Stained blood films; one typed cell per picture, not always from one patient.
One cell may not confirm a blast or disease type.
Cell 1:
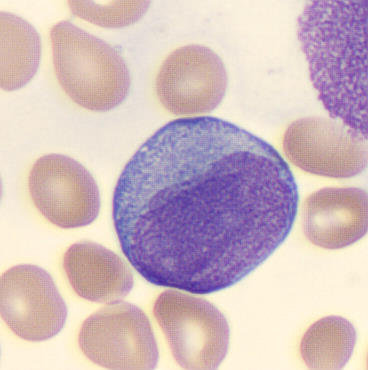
Myeloblast.
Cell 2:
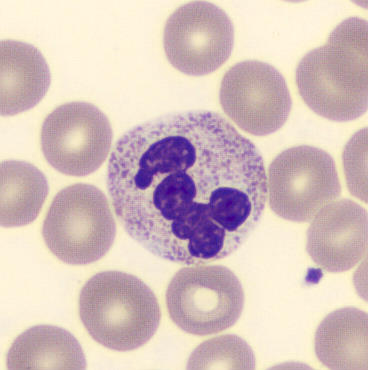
Neutrophil.
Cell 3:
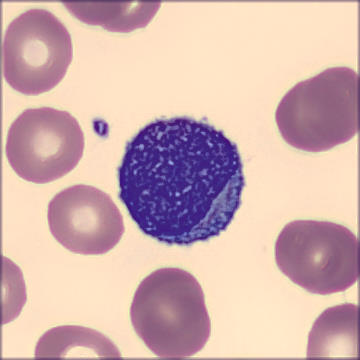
Myeloblast.
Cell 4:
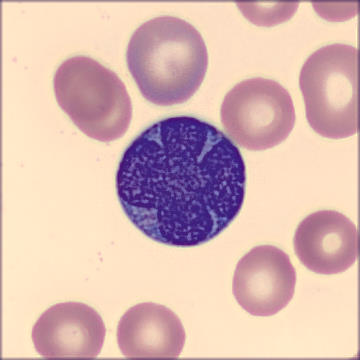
Acute promyelocytic leukemia (AML-M3) cell.
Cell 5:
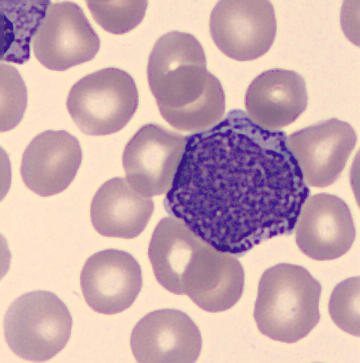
Myelocyte.
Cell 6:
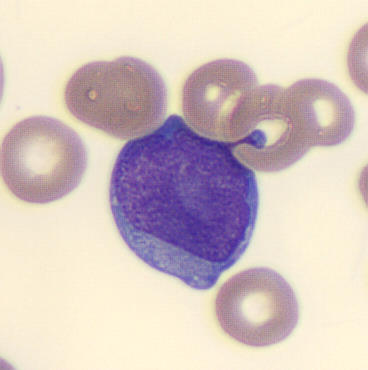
Myeloblast.